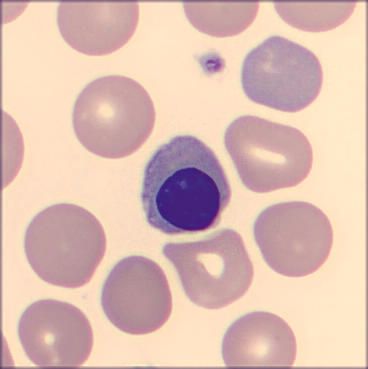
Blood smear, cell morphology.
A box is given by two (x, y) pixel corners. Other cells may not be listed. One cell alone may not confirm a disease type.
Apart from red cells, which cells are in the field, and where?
Erythroblast: (139, 134)-(230, 236)